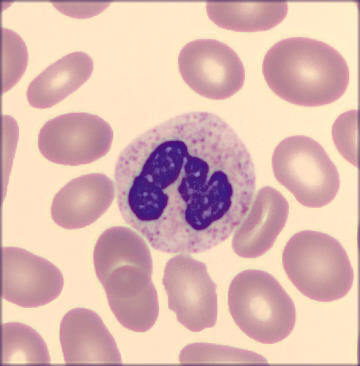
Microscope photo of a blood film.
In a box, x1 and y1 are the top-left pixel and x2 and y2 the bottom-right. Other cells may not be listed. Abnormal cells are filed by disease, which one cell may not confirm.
Neutrophil: x1=112 y1=108 x2=255 y2=257